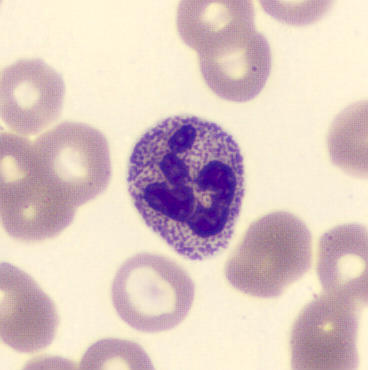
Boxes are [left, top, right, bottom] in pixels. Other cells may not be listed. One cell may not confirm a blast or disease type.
Stained blood film.
Neutrophil: [124, 111, 251, 263]